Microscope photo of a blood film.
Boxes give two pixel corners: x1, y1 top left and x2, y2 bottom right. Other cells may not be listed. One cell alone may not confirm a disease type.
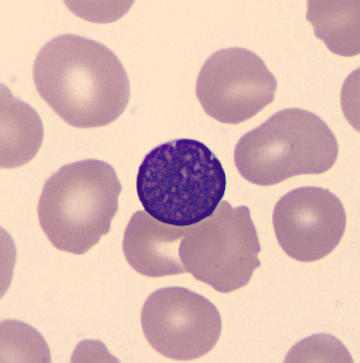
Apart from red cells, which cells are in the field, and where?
Follicular lymphoma cell: x1=134 y1=136 x2=227 y2=227